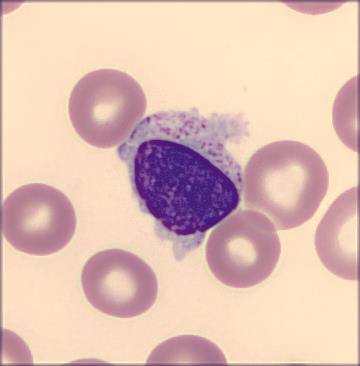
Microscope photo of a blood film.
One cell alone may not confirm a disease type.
This is a large granular lymphocyte.